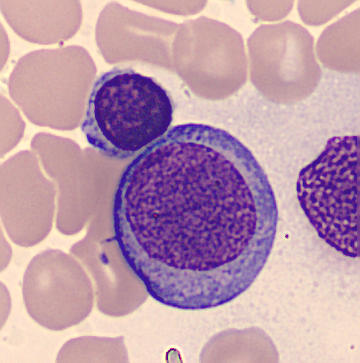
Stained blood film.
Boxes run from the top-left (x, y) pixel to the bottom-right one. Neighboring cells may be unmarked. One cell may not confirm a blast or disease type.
(77, 63) to (172, 153): lymphocyte
(111, 123) to (280, 310): monoblast